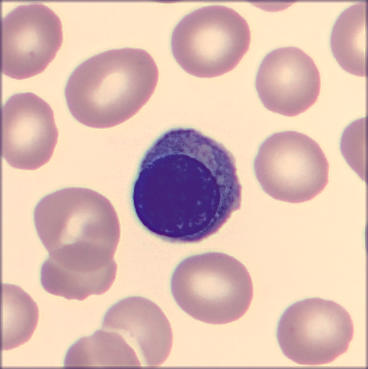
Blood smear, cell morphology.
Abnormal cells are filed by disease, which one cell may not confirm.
The cell is an erythroblast.